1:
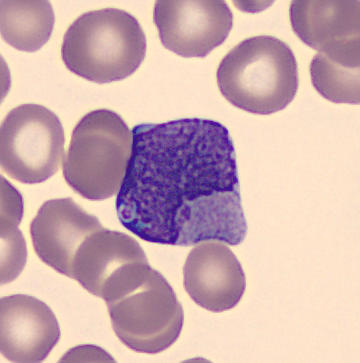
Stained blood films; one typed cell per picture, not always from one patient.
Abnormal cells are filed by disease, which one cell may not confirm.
Acute promyelocytic leukemia (AML-M3) cell.
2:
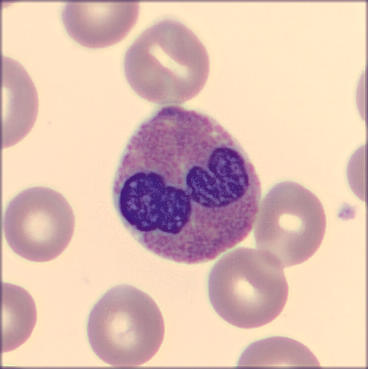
Eosinophil.
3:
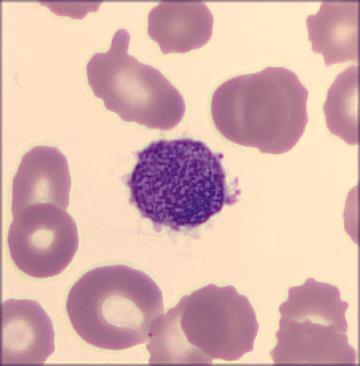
Giant platelet.
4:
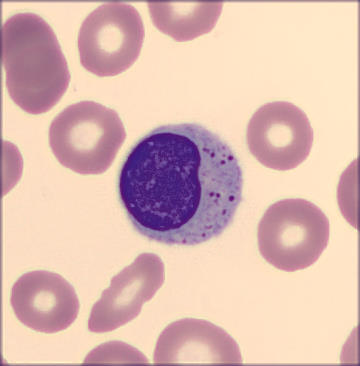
Large granular lymphocyte.